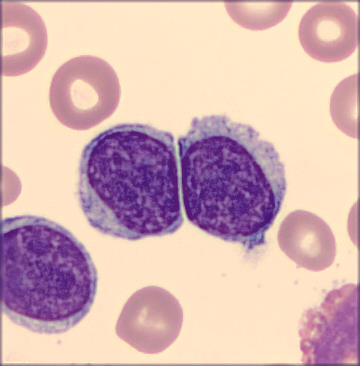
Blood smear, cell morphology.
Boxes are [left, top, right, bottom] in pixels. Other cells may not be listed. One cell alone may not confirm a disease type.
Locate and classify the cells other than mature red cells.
3 cells are marked: chronic lymphocytic leukemia cell (3).
Chronic lymphocytic leukemia cell: [0, 213, 99, 336]
Chronic lymphocytic leukemia cell: [74, 120, 183, 241]
Chronic lymphocytic leukemia cell: [178, 113, 287, 247]